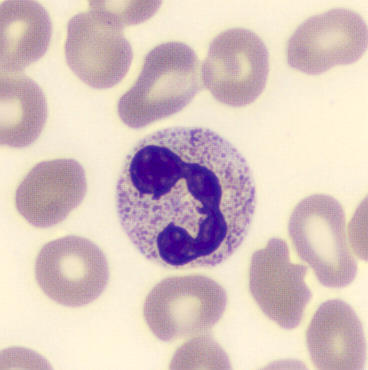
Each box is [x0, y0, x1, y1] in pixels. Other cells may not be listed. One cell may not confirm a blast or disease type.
Peripheral blood smear.
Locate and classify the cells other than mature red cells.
Neutrophil: [114, 122, 258, 271]